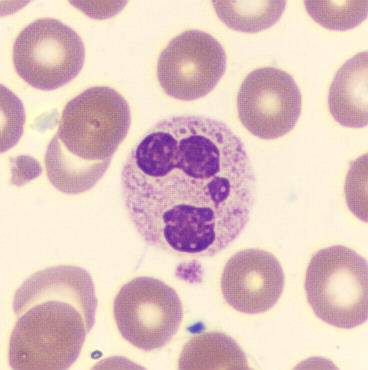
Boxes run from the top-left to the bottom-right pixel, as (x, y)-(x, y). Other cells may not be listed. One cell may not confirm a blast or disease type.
Blood smear, cell morphology.
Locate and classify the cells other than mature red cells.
Neutrophil: (119, 112)-(259, 260)